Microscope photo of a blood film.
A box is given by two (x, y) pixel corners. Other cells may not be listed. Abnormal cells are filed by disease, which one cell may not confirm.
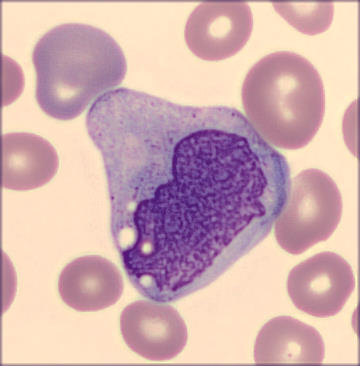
(86, 87)-(289, 303): monocyte